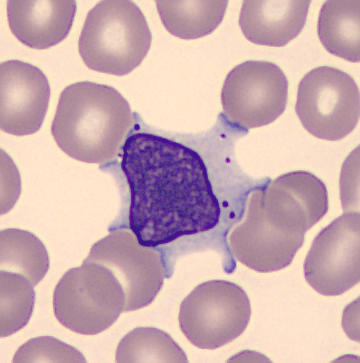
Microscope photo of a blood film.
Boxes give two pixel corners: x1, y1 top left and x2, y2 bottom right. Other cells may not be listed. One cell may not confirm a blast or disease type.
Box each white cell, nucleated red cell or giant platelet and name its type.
Large granular lymphocyte: x1=100 y1=104 x2=229 y2=245